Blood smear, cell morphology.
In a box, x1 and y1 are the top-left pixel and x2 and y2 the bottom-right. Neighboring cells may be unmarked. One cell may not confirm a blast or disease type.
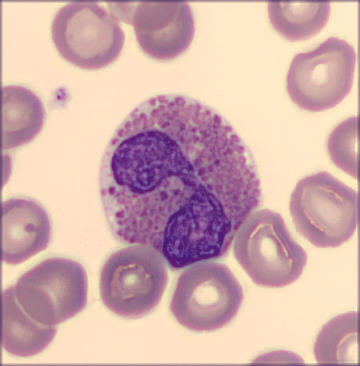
Eosinophil: x1=96 y1=91 x2=262 y2=270